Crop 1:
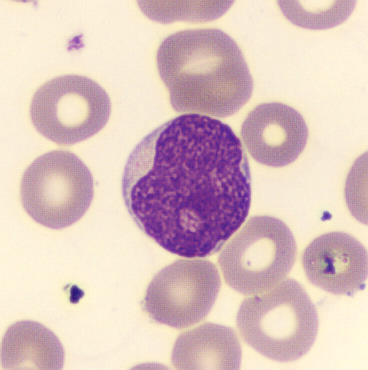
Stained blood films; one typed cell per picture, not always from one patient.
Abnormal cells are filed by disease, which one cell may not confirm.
Myeloblast.
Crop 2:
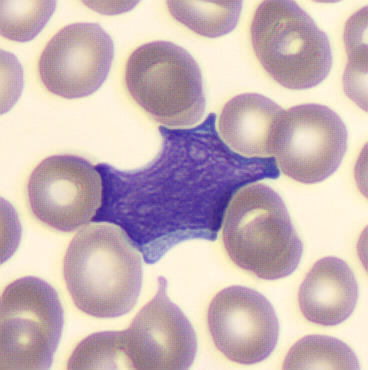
Undifferentiated blast.